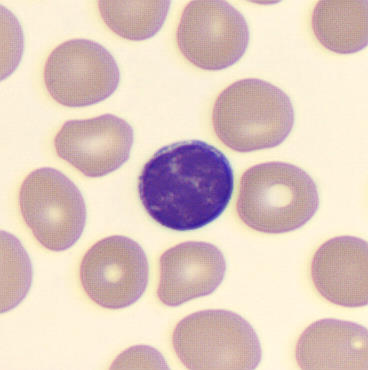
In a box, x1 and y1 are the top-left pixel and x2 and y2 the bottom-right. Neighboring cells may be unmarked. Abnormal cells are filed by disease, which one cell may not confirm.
Stained blood film.
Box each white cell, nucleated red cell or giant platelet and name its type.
Chronic lymphocytic leukemia cell: x1=136 y1=136 x2=234 y2=232